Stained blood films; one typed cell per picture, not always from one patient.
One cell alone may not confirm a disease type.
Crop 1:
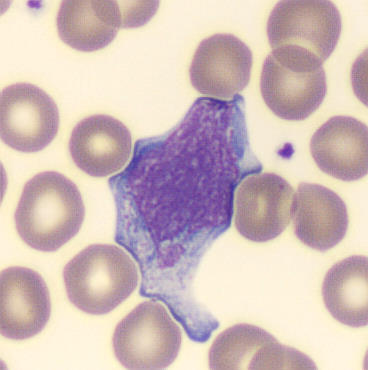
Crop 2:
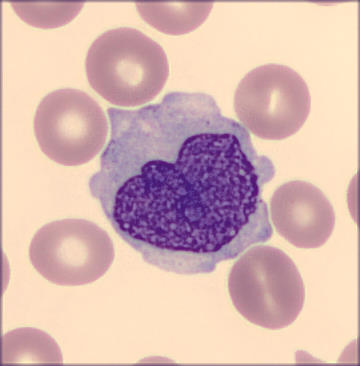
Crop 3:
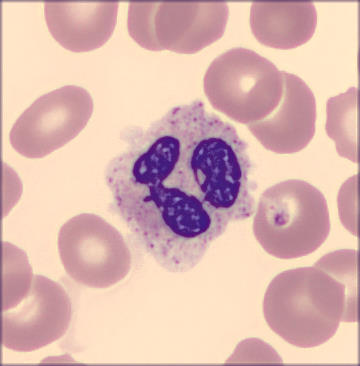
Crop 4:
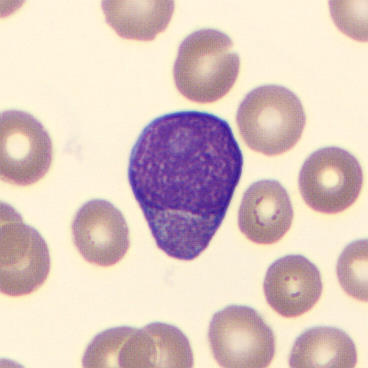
Crop 1: hyperbasophilic/activated lymphocyte
Crop 2: monocyte
Crop 3: neutrophil
Crop 4: myeloblast